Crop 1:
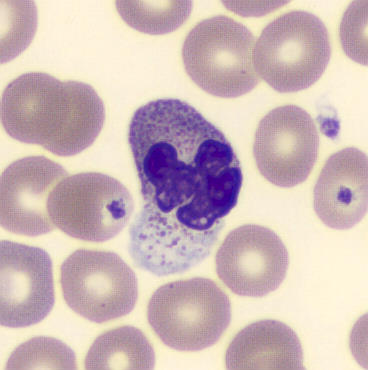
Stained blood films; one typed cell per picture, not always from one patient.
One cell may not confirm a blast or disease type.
Neutrophil.
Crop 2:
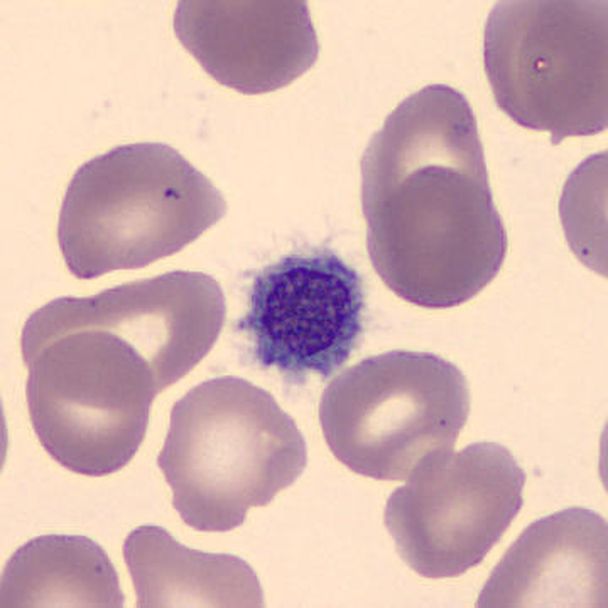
Giant platelet.
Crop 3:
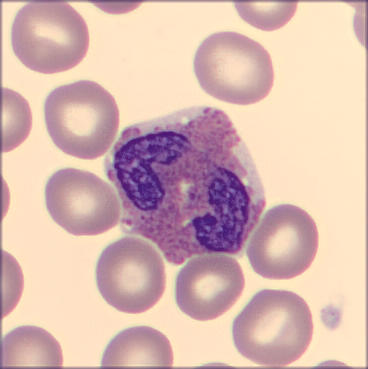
Eosinophil.